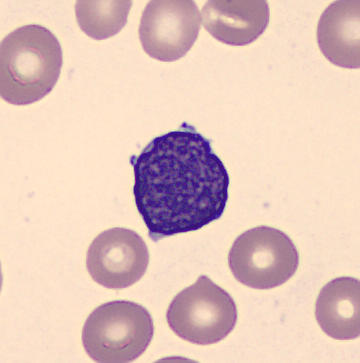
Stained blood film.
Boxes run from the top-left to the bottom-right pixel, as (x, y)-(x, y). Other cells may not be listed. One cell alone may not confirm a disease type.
(130, 122)-(230, 240): lymphoblast